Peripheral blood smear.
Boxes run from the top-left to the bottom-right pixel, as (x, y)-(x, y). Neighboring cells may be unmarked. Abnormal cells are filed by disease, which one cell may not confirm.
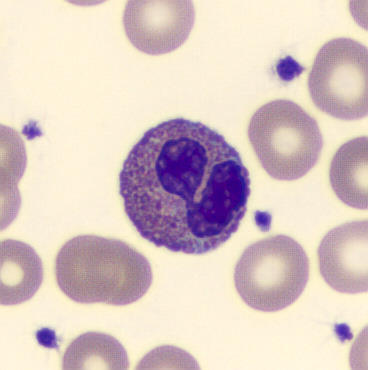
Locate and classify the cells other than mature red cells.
Eosinophil: (115, 116)-(253, 258)